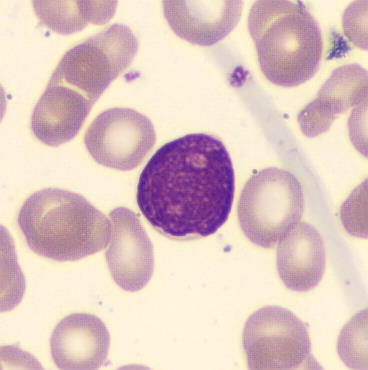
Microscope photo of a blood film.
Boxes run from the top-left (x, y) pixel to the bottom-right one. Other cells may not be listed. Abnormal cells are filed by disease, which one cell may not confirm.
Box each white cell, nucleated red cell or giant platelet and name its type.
Lymphoblast: (135, 128) to (238, 243)